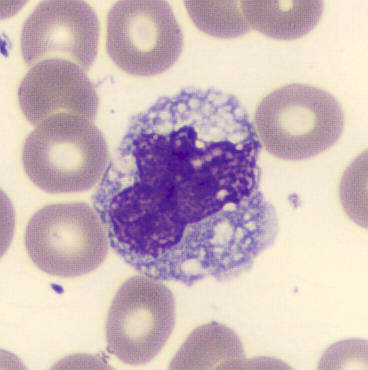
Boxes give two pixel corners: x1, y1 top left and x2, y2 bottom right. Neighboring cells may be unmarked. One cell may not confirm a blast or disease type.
Microscope photo of a blood film.
Monocyte: x1=91 y1=84 x2=273 y2=291